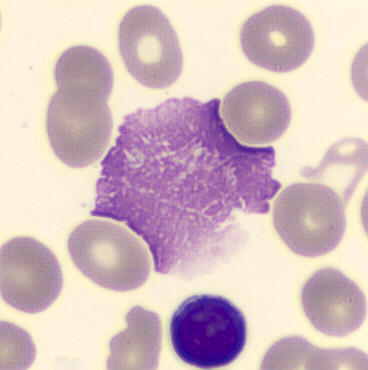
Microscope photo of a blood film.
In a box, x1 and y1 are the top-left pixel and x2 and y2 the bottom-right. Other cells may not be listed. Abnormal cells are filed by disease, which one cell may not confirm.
Lysed cell: x1=87 y1=94 x2=280 y2=279